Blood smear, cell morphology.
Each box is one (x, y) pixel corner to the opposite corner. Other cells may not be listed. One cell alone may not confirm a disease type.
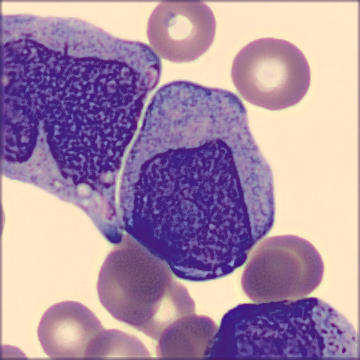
Acute promyelocytic leukemia (AML-M3) cell: (0, 0) to (128, 258)
Acute promyelocytic leukemia (AML-M3) cell: (116, 80) to (274, 279)